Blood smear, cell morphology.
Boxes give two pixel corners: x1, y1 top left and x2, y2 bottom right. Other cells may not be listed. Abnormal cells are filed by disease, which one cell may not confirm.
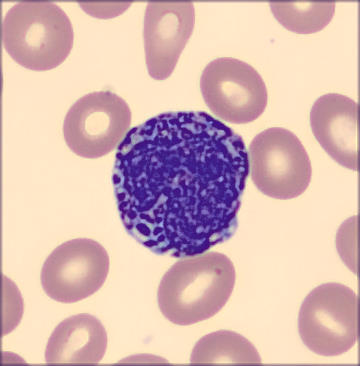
Basophil: x1=109 y1=106 x2=250 y2=257